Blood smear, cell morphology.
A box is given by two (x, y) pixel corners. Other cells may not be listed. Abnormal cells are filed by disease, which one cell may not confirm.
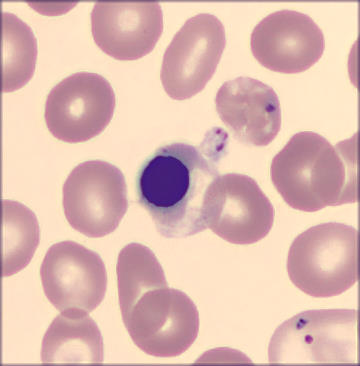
Erythroblast: (136, 138)-(221, 238)